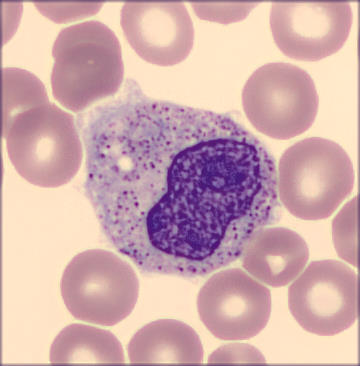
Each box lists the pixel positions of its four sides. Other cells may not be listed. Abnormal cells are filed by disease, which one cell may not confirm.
Peripheral blood smear.
Neutrophil: left=81, top=92, right=279, bottom=279